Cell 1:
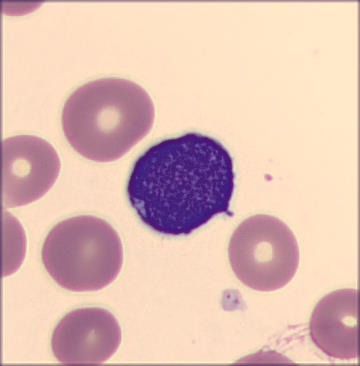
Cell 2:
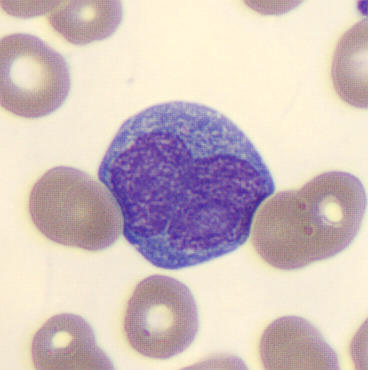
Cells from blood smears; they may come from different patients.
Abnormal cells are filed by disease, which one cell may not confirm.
Cell 1: lymphoblast
Cell 2: myeloblast